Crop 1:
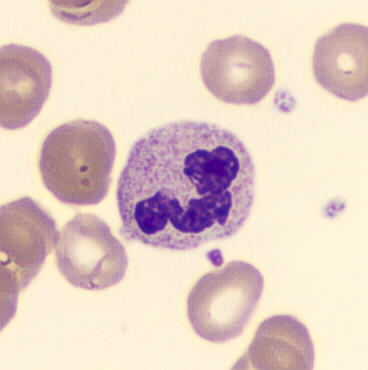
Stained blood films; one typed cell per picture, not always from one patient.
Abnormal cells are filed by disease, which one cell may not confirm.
Neutrophil.
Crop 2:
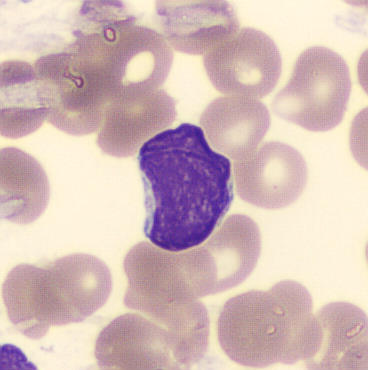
Lymphocyte.